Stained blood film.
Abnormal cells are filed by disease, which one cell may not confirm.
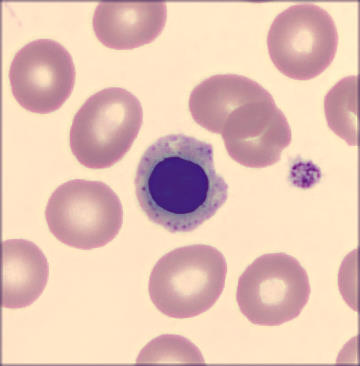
Classified as an erythroblast.